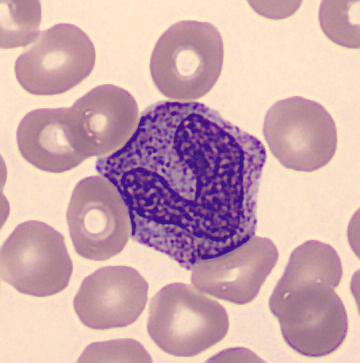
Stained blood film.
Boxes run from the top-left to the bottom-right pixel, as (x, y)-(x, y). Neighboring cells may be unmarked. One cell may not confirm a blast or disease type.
Metamyelocyte: (94, 98)-(269, 271)